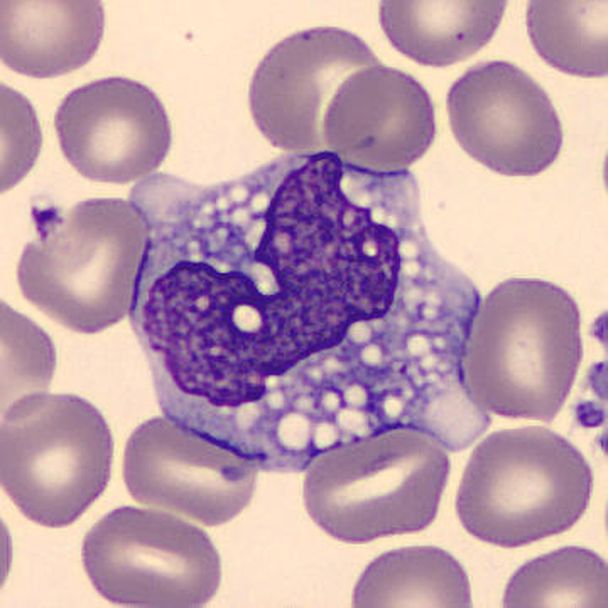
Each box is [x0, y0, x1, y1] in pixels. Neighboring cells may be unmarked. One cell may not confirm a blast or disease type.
Microscope photo of a blood film.
Monocyte: [134, 140, 485, 505]